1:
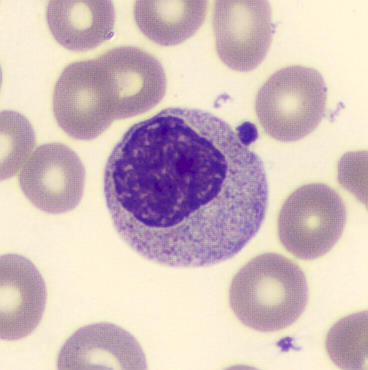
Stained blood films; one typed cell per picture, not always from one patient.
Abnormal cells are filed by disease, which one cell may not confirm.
Myelocyte.
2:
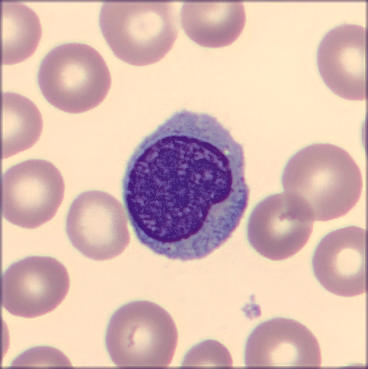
Lymphocyte.
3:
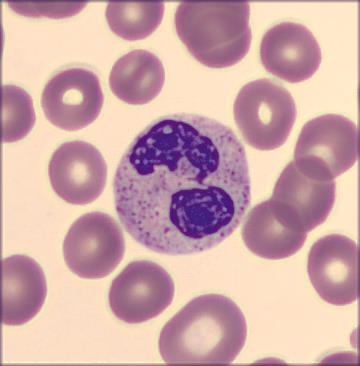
Neutrophil.
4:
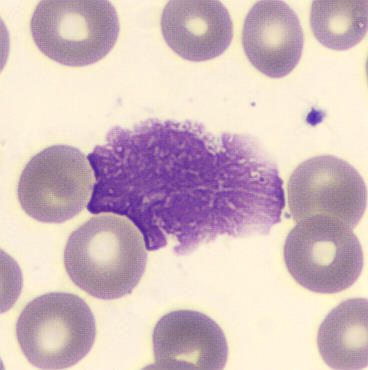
Lysed cell.